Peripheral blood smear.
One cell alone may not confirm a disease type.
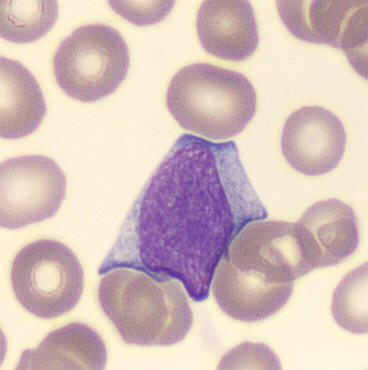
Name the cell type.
The cell is an undifferentiated blast.